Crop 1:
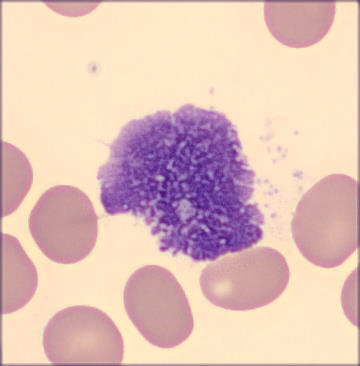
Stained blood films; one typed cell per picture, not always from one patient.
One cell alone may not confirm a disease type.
Lysed cell.
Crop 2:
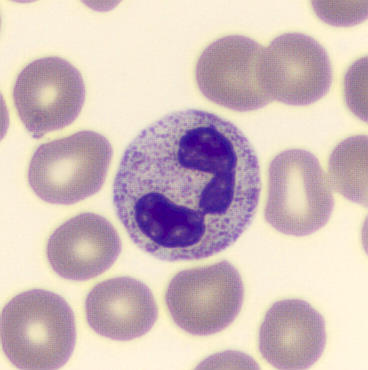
Neutrophil.
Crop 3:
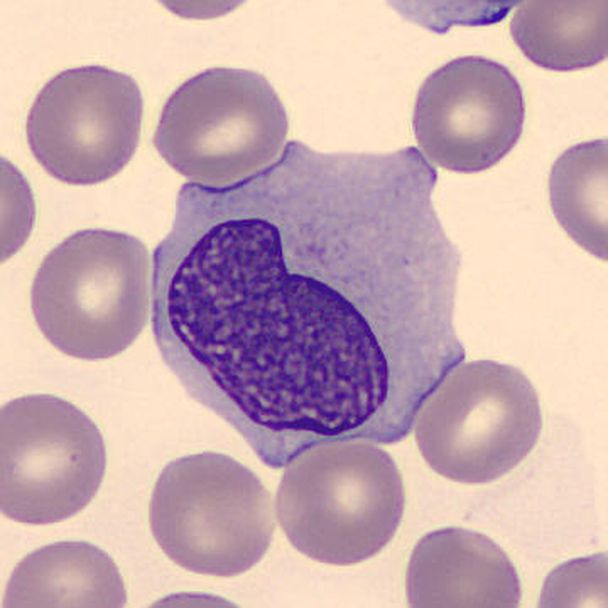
Monocyte.
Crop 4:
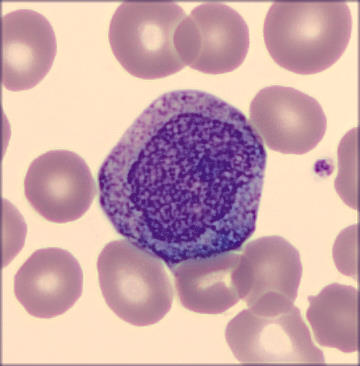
Promyelocyte.
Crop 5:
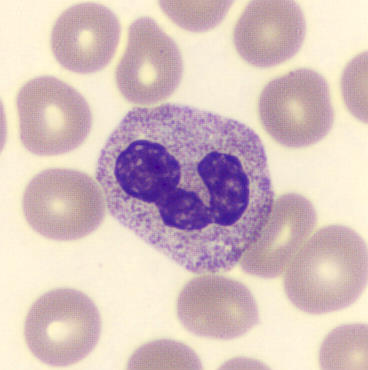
Neutrophil.
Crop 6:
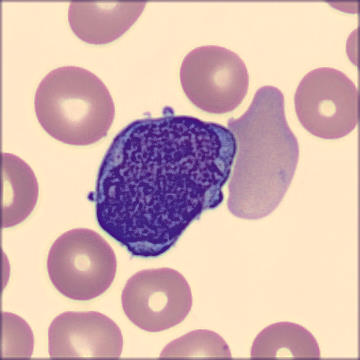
Acute promyelocytic leukemia (AML-M3) cell.